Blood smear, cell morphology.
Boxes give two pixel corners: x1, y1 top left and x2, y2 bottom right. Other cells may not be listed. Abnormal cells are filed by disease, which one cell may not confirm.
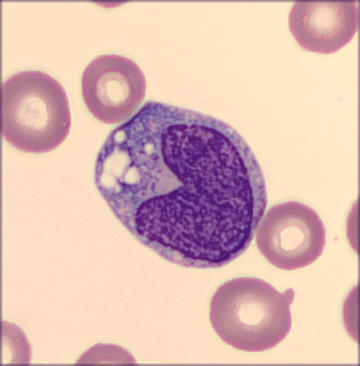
x1=91 y1=99 x2=269 y2=271: monocyte